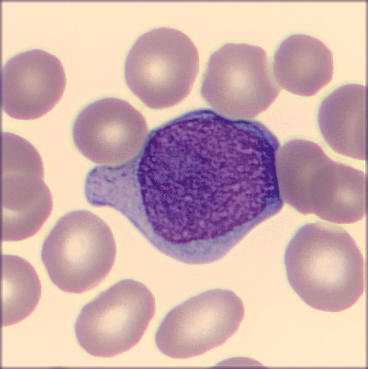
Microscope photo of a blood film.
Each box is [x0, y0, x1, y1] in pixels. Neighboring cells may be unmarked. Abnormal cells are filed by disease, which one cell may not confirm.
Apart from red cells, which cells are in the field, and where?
Myeloblast: [97, 107, 283, 267]